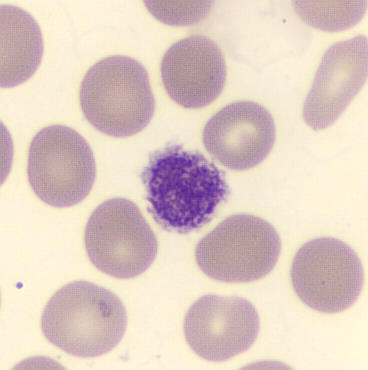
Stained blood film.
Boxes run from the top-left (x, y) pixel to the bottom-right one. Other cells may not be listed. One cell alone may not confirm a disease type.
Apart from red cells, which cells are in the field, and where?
Giant platelet: (139, 145) to (229, 234)